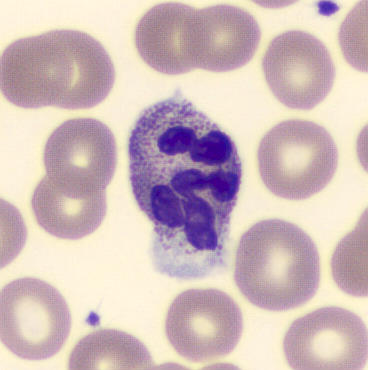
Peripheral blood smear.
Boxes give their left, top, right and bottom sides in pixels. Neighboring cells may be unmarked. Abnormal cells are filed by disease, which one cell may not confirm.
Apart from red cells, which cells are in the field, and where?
Neutrophil: left=124, top=96, right=248, bottom=279